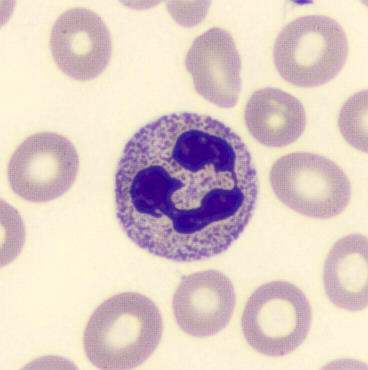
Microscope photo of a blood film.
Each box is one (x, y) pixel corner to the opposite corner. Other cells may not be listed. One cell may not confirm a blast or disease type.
Neutrophil: (111, 108) to (261, 265)